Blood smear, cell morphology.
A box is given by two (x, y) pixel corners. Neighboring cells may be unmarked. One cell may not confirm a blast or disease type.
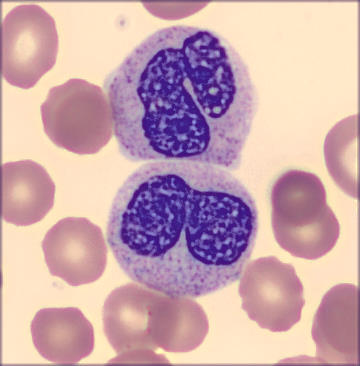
(103, 23)-(257, 171): neutrophil
(104, 156)-(259, 298): neutrophil